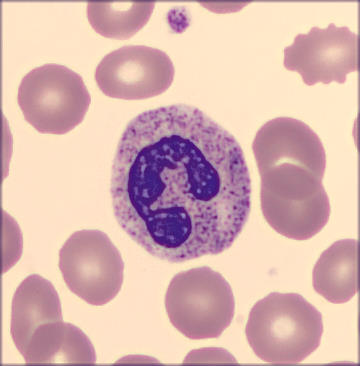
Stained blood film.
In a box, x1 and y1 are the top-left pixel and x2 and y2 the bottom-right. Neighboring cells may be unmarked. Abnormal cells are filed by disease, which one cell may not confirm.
Neutrophil: x1=108 y1=103 x2=252 y2=264